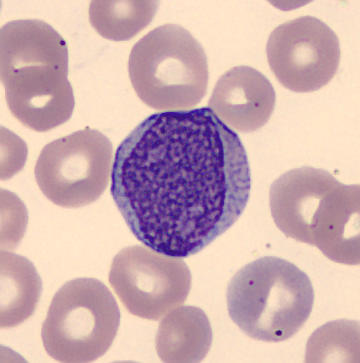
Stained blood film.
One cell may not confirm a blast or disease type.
The cell is a myeloblast.